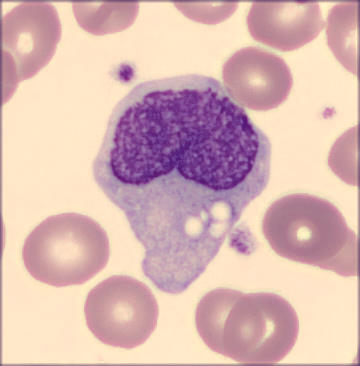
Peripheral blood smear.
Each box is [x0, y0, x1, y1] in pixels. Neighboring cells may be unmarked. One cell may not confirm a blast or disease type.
Monocyte: [93, 70, 268, 292]